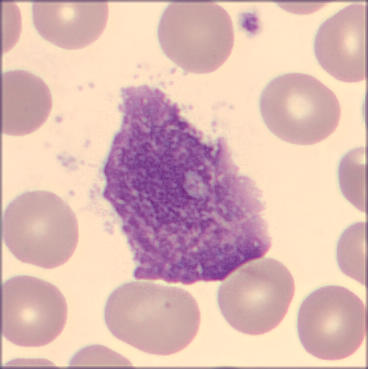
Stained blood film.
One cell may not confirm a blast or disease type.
Lysed cell.